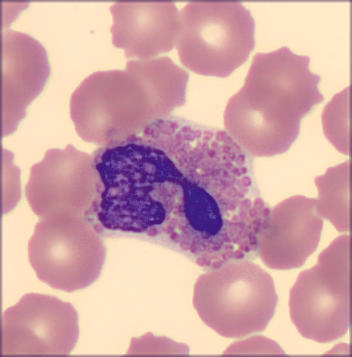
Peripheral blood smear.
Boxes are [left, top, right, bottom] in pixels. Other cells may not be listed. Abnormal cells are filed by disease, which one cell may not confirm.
[85, 113, 266, 271]: eosinophil